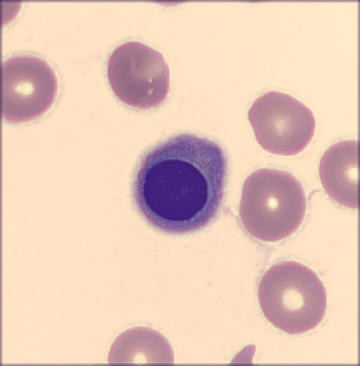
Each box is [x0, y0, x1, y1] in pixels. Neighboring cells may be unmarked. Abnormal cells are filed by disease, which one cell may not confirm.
Stained blood film.
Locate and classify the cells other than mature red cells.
Erythroblast: [131, 133, 228, 236]